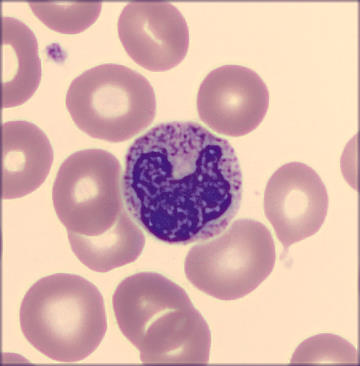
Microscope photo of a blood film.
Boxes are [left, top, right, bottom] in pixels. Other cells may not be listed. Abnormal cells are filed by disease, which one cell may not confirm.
Neutrophil: [121, 119, 243, 245]